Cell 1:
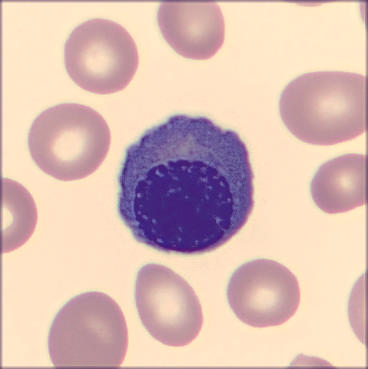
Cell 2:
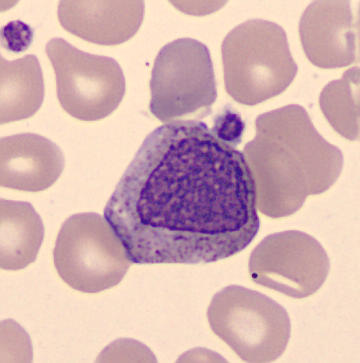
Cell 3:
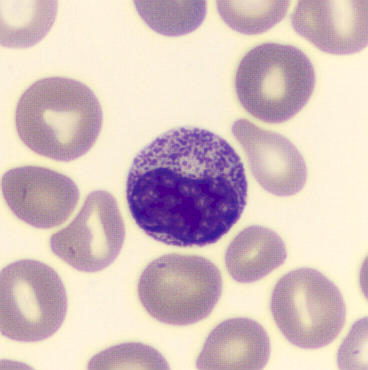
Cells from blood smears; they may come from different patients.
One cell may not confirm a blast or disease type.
Cell 1: erythroblast
Cell 2: myelocyte
Cell 3: metamyelocyte